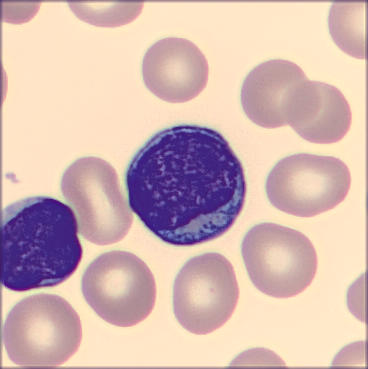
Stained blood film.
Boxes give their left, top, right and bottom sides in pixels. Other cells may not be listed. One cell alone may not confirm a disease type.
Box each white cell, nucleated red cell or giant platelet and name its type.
Chronic lymphocytic leukemia cell: left=1, top=193, right=81, bottom=293
Chronic lymphocytic leukemia cell: left=122, top=120, right=249, bottom=247